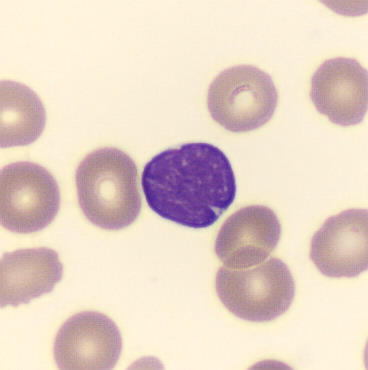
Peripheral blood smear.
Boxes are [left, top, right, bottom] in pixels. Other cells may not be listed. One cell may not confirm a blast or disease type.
[140, 137, 238, 230]: follicular lymphoma cell